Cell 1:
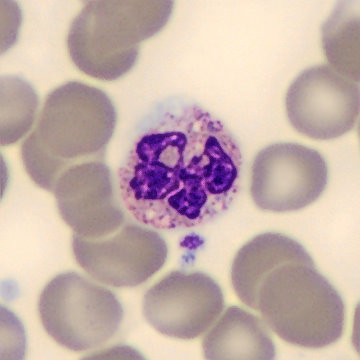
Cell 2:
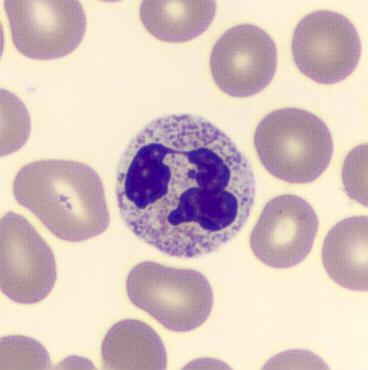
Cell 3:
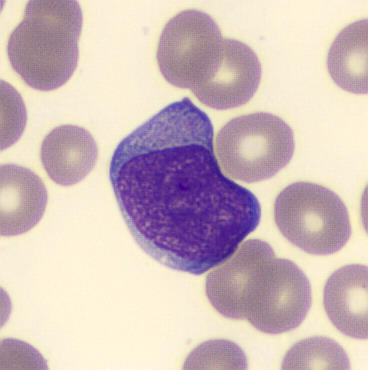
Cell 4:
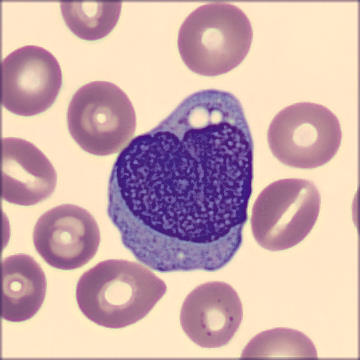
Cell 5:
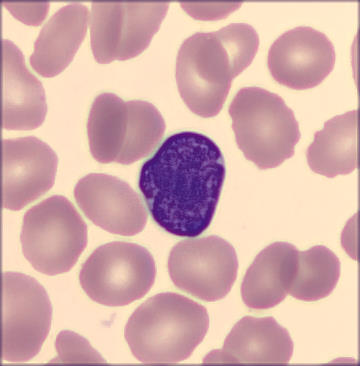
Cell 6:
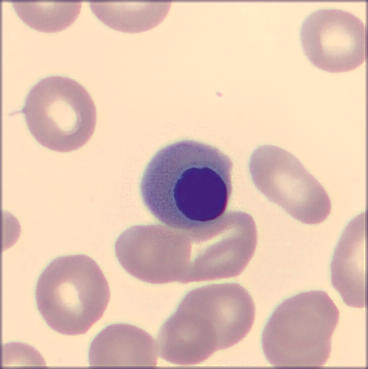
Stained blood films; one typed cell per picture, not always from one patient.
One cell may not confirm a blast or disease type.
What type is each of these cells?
Cell 1: neutrophil
Cell 2: neutrophil
Cell 3: undifferentiated blast
Cell 4: acute promyelocytic leukemia (AML-M3) cell
Cell 5: lymphoblast
Cell 6: erythroblast